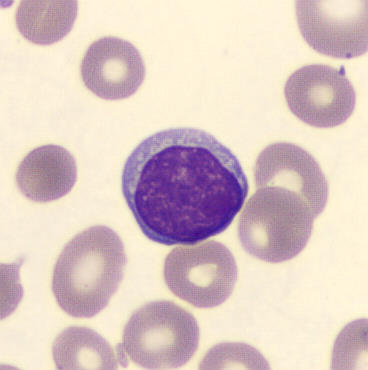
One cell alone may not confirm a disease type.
Blood smear, cell morphology.
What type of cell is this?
The cell is a lymphocyte.